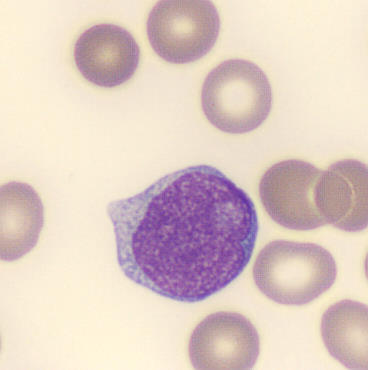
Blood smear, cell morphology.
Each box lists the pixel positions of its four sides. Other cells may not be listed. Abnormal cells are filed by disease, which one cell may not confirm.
Undifferentiated blast: left=107, top=160, right=261, bottom=304